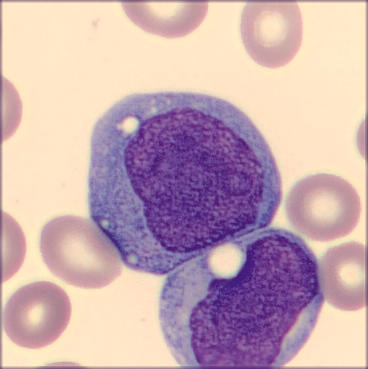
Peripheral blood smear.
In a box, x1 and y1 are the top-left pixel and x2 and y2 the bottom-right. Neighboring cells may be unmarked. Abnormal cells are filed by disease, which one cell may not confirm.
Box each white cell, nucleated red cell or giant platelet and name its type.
Monoblast: x1=86 y1=77 x2=281 y2=267
Monoblast: x1=153 y1=239 x2=318 y2=369